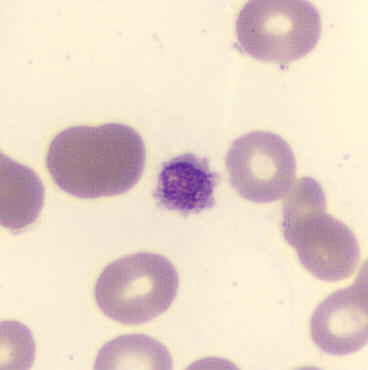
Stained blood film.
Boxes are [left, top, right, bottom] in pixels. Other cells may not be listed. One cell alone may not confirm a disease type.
Giant platelet: [153, 153, 219, 215]